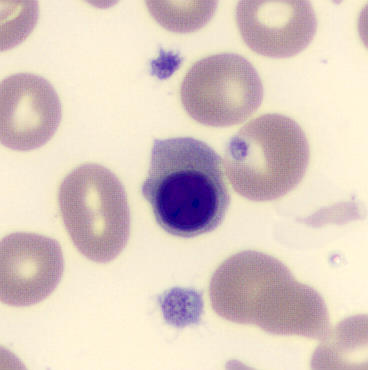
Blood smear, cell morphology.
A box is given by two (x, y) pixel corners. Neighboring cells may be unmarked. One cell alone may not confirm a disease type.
Erythroblast: (142, 136)-(229, 239)